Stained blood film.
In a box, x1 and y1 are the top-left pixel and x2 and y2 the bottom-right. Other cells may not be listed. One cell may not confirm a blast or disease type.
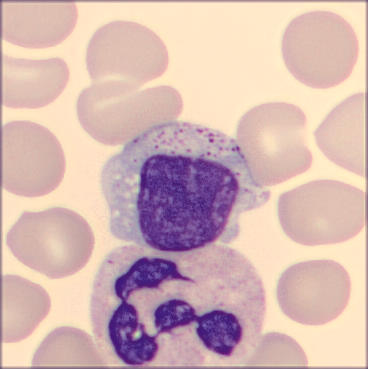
x1=78 y1=256 x2=255 y2=365: neutrophil
x1=98 y1=119 x2=258 y2=257: large granular lymphocyte